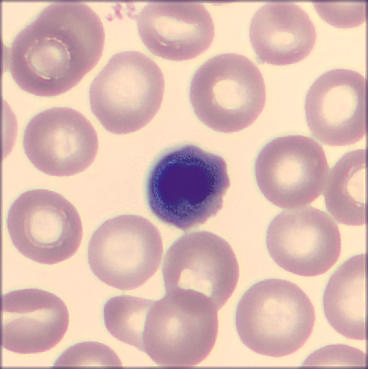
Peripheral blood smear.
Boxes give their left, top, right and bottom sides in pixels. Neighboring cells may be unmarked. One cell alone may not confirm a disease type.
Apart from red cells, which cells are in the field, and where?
Erythroblast: left=142, top=143, right=230, bottom=228